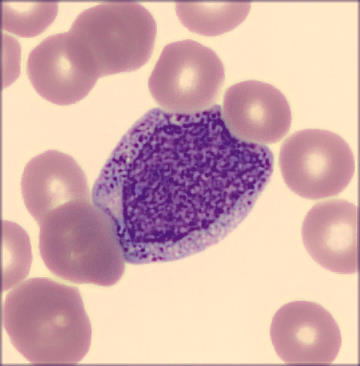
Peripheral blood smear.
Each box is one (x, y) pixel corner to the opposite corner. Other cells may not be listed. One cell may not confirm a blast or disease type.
(90, 102) to (274, 265): promyelocyte